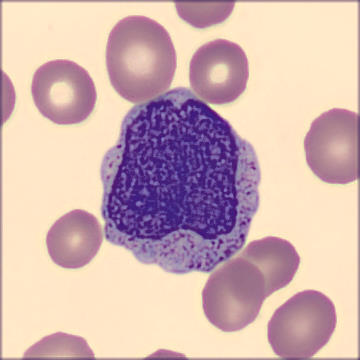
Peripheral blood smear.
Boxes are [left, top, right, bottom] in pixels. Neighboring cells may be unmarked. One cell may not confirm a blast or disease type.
Acute promyelocytic leukemia (AML-M3) cell: [97, 88, 263, 273]